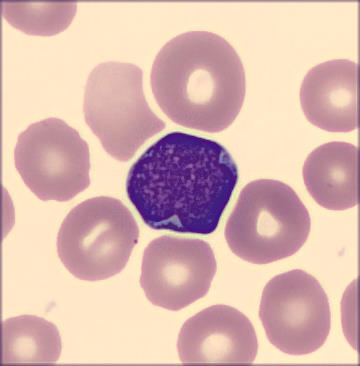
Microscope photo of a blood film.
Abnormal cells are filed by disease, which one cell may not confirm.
Classified as a follicular lymphoma cell.